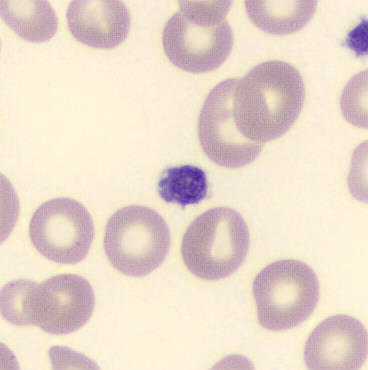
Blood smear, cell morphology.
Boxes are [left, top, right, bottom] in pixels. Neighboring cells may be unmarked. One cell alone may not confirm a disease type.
[150, 157, 213, 208]: giant platelet